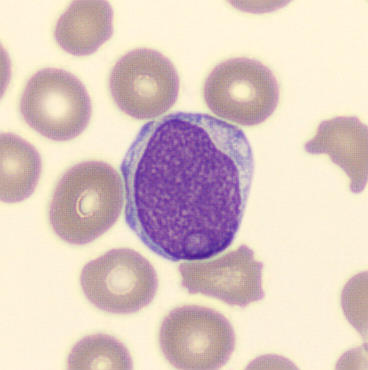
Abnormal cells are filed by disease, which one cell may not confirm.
Stained blood film.
Myeloblast.